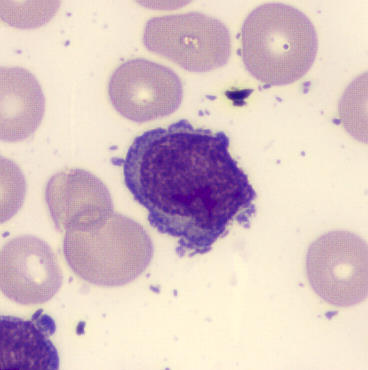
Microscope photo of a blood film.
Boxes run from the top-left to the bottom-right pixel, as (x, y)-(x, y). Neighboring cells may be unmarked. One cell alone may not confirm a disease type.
(123, 118)-(258, 259): lymphoblast